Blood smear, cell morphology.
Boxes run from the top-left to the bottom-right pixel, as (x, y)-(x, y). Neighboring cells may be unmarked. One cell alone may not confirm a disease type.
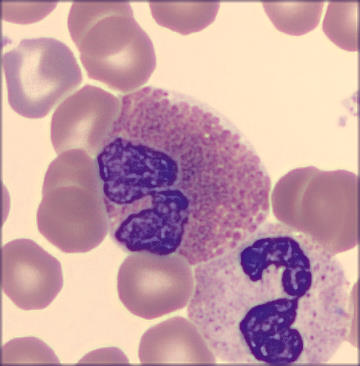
Eosinophil: (95, 84)-(269, 268)